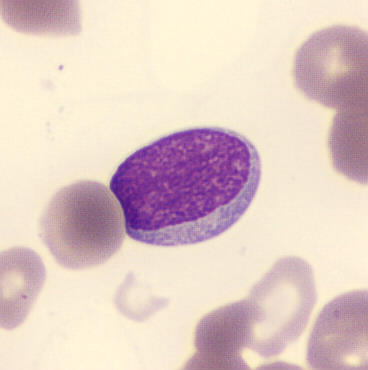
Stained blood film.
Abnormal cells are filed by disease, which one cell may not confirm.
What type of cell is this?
This is a myeloblast.